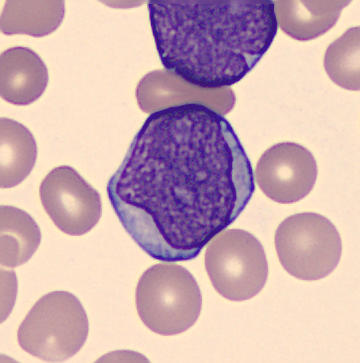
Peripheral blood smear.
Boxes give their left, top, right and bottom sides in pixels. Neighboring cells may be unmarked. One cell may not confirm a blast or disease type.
left=104, top=98, right=253, bottom=261: lymphoblast
left=144, top=0, right=270, bottom=102: lymphocyte